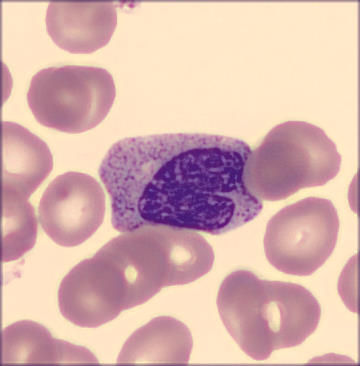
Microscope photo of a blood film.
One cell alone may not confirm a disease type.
This is a metamyelocyte.